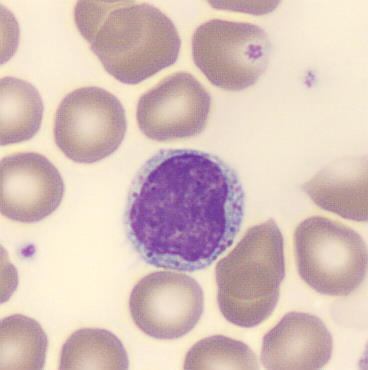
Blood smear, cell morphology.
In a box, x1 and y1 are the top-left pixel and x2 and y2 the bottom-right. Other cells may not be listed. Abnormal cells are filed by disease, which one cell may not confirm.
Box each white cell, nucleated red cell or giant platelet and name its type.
Large granular lymphocyte: x1=123 y1=145 x2=248 y2=274